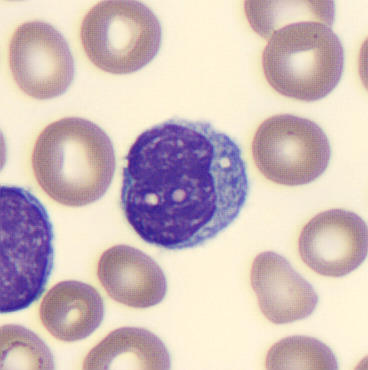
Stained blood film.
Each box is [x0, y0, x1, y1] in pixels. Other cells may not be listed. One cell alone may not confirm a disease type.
[0, 180, 58, 315]: chronic lymphocytic leukemia cell
[117, 112, 252, 254]: chronic lymphocytic leukemia cell